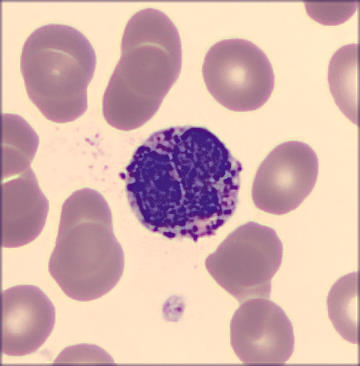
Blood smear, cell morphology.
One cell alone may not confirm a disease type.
This is a basophil.